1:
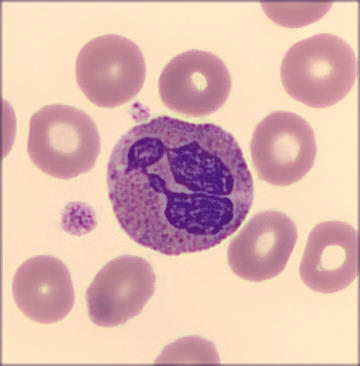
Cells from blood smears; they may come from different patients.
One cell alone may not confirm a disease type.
Eosinophil.
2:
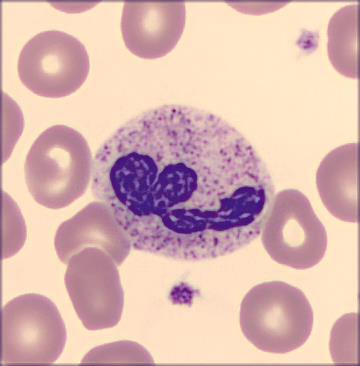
Neutrophil.